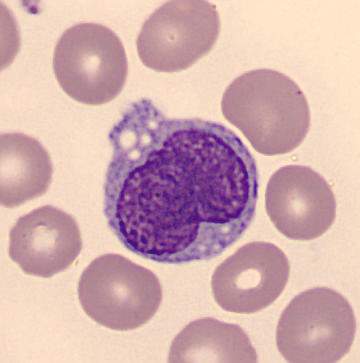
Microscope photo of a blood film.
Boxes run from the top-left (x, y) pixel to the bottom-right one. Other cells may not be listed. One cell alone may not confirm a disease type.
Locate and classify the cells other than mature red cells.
Monoblast: (100, 106) to (259, 265)